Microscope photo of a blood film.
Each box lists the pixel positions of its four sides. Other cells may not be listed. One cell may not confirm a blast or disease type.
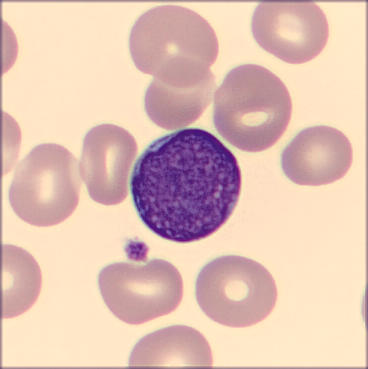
Lymphoblast: left=128, top=125, right=243, bottom=243